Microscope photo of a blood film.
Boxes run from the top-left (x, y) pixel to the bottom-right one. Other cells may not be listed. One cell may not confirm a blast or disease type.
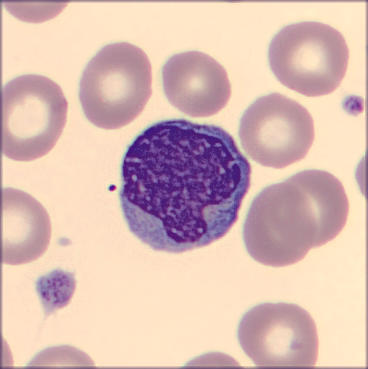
(117, 117) to (252, 256): monocyte